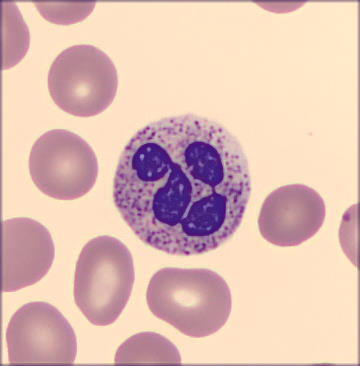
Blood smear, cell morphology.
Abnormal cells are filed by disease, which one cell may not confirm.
Classified as a neutrophil.